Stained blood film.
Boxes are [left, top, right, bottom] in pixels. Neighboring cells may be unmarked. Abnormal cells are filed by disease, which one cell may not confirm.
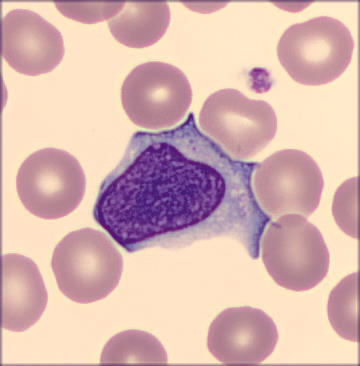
[91, 117, 267, 255]: hyperbasophilic/activated lymphocyte